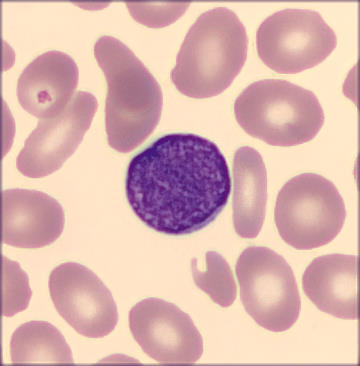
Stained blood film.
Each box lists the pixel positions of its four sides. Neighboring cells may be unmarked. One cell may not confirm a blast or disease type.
Lymphoblast: left=123, top=132, right=230, bottom=237